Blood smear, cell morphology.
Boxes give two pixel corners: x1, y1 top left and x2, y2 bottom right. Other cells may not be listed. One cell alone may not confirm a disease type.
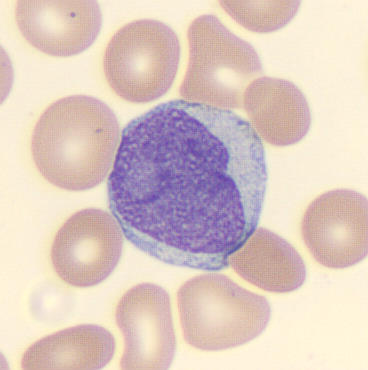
x1=103 y1=98 x2=271 y2=273: mantle cell lymphoma cell